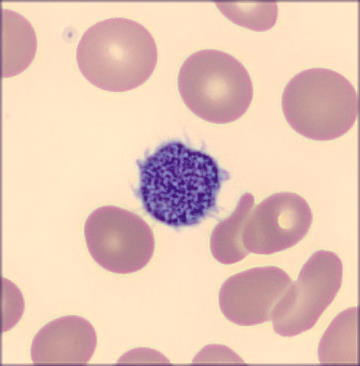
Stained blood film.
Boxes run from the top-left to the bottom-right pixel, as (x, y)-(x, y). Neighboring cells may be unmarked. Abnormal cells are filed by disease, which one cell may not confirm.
Giant platelet: (133, 135)-(225, 229)